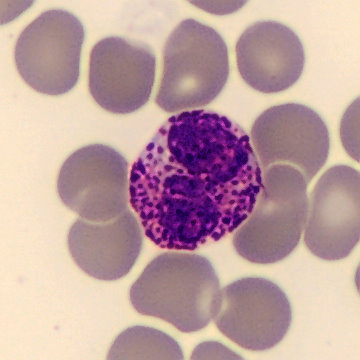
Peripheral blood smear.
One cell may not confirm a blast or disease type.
Classified as a basophil.